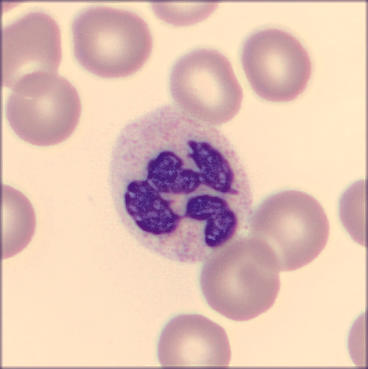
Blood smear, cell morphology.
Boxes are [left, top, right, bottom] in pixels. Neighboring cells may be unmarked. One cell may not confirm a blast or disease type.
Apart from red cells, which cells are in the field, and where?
Neutrophil: [106, 106, 252, 266]